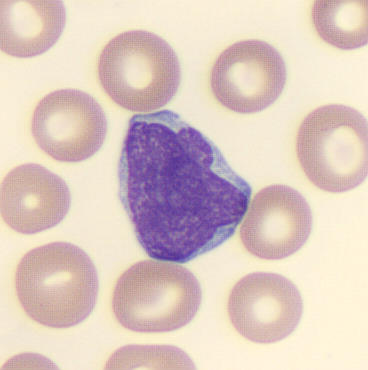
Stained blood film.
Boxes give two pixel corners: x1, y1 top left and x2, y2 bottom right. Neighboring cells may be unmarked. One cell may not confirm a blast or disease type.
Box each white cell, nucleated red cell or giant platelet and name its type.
Lymphoblast: x1=113 y1=100 x2=253 y2=266